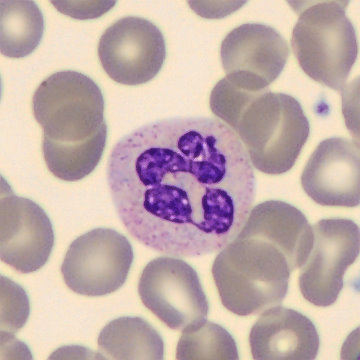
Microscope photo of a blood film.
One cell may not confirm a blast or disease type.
Neutrophil.